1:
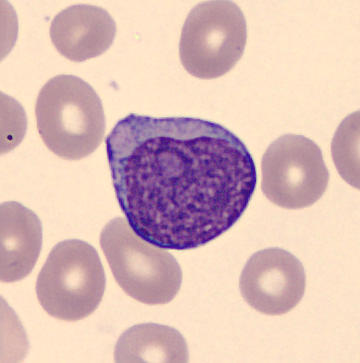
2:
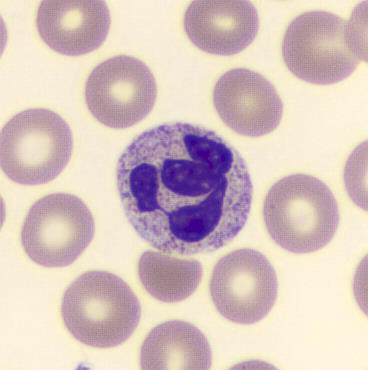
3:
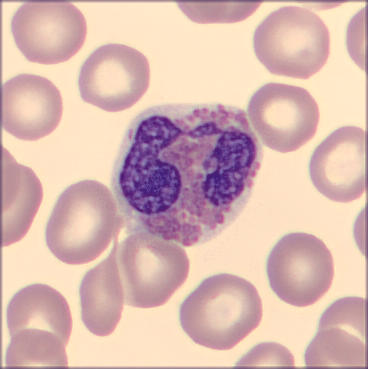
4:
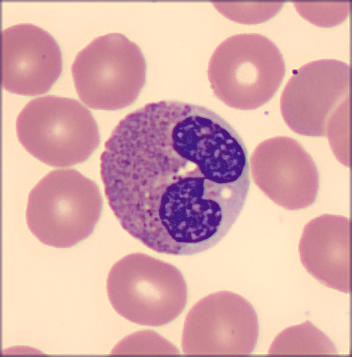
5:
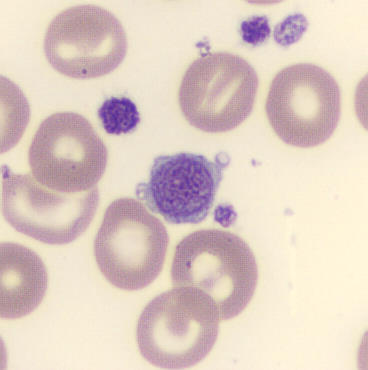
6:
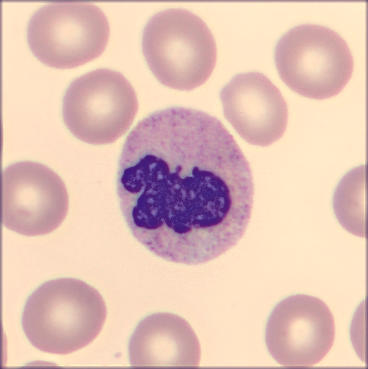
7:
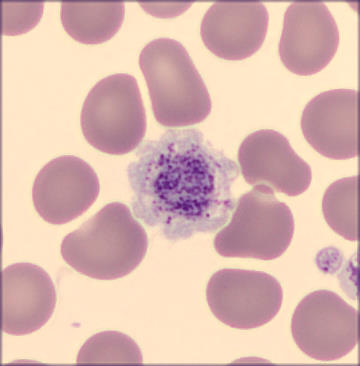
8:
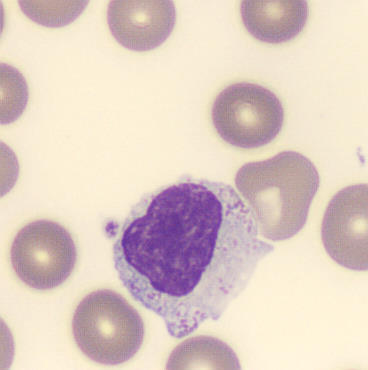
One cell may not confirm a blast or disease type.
Stained blood films; one typed cell per picture, not always from one patient.
1: lymphoblast
2: neutrophil
3: eosinophil
4: eosinophil
5: giant platelet
6: neutrophil
7: giant platelet
8: large granular lymphocyte